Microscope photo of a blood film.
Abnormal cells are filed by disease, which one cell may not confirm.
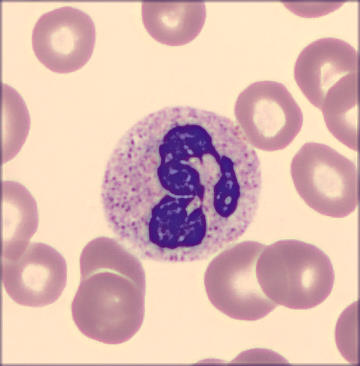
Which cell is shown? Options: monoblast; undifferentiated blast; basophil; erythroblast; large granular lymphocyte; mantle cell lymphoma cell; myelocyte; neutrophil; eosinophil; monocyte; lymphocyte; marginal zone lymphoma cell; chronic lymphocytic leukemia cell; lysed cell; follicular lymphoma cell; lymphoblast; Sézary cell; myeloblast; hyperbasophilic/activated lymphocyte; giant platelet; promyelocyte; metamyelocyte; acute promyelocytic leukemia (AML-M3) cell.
Neutrophil.